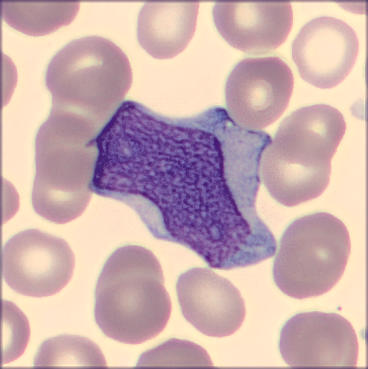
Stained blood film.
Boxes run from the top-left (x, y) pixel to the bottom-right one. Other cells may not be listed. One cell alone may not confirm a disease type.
Myeloblast: (86, 101) to (273, 271)